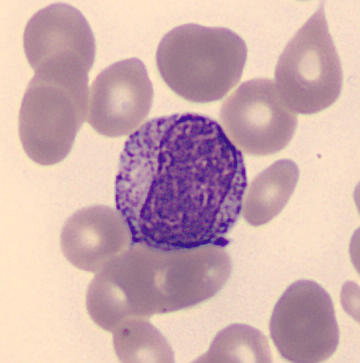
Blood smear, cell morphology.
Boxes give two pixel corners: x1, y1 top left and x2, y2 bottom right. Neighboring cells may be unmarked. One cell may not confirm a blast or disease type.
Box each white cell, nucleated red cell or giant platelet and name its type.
Myelocyte: x1=113 y1=111 x2=249 y2=253